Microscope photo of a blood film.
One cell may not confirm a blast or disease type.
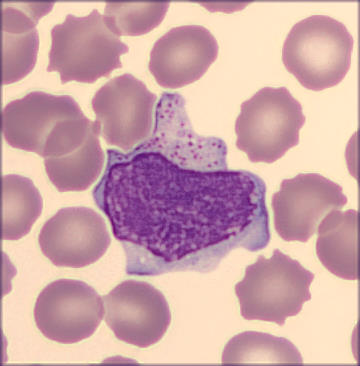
Cell type: large granular lymphocyte.